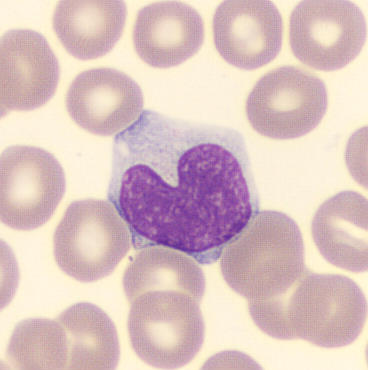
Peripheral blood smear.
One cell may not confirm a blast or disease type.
The cell is a hyperbasophilic/activated lymphocyte.